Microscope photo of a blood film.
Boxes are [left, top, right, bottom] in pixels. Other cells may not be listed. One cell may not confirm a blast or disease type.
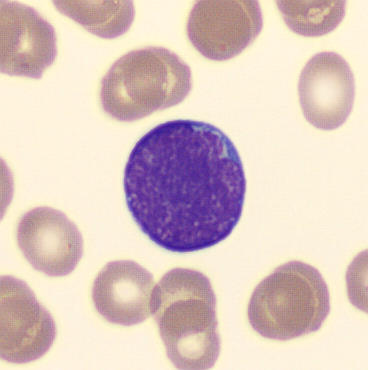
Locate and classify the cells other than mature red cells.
Mantle cell lymphoma cell: [119, 116, 252, 258]